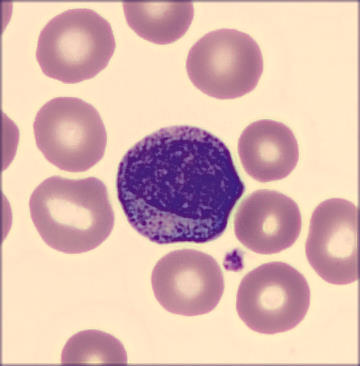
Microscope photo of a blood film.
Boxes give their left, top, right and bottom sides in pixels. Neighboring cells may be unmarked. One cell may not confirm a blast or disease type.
Myelocyte: left=113, top=122, right=244, bottom=247